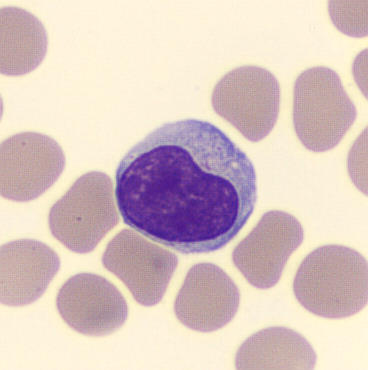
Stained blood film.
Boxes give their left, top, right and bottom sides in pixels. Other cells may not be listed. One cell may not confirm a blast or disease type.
Hyperbasophilic/activated lymphocyte: left=113, top=116, right=260, bottom=258